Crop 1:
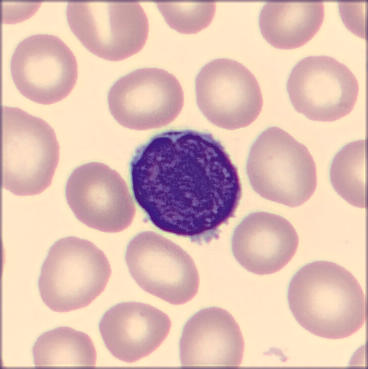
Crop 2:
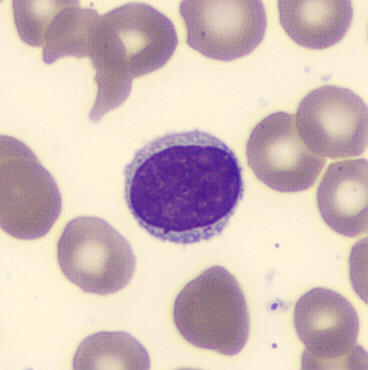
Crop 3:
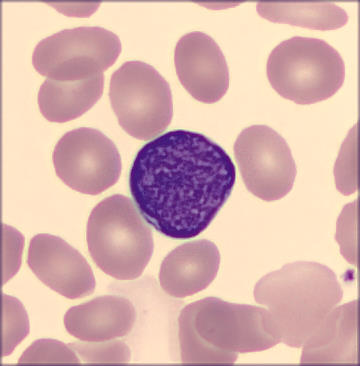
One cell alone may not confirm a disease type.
Stained blood films; one typed cell per picture, not always from one patient.
Crop 1: Sézary cell
Crop 2: large granular lymphocyte
Crop 3: lymphoblast